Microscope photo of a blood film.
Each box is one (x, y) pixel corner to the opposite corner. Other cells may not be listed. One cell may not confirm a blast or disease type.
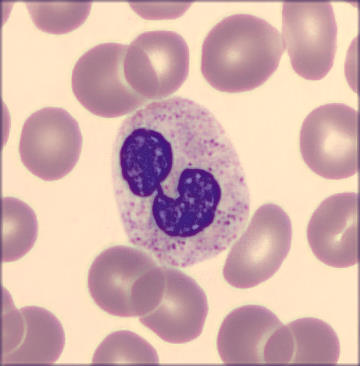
Neutrophil: (108, 98) to (249, 269)